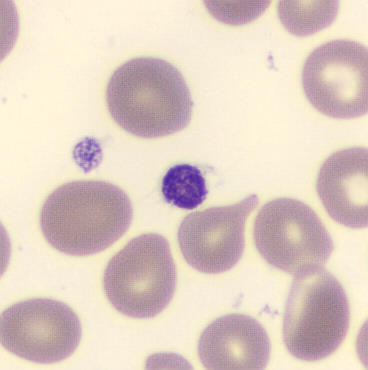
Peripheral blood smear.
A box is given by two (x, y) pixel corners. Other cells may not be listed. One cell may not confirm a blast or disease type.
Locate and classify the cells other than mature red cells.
Giant platelet: (150, 142)-(213, 212)